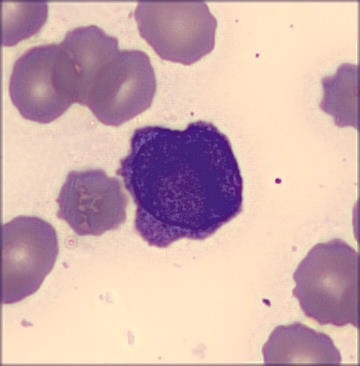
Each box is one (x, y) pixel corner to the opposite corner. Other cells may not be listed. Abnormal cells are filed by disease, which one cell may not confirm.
Microscope photo of a blood film.
Acute promyelocytic leukemia (AML-M3) cell: (120, 118) to (245, 250)